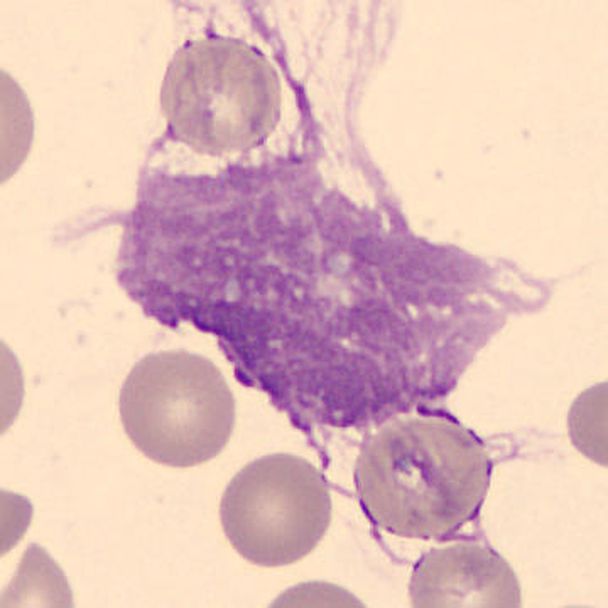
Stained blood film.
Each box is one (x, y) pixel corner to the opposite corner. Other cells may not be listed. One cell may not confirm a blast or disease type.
Lysed cell: (62, 105) to (546, 473)